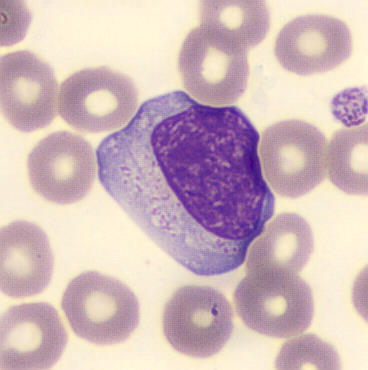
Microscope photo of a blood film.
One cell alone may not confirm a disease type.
Hyperbasophilic/activated lymphocyte.